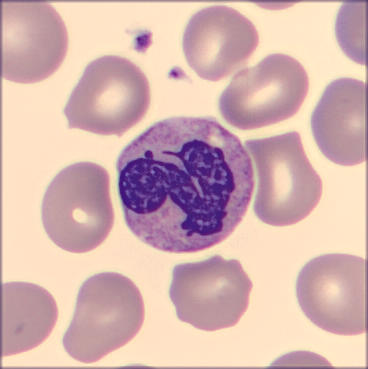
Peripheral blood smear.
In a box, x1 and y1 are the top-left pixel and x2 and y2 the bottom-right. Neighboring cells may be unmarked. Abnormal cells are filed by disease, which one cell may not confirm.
Neutrophil: x1=113 y1=115 x2=255 y2=257